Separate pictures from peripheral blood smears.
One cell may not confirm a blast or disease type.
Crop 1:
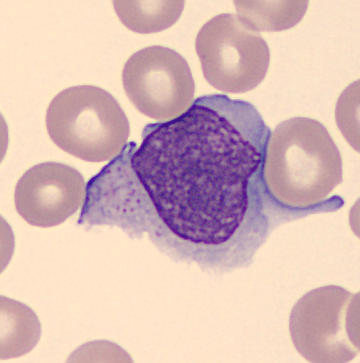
Hyperbasophilic/activated lymphocyte.
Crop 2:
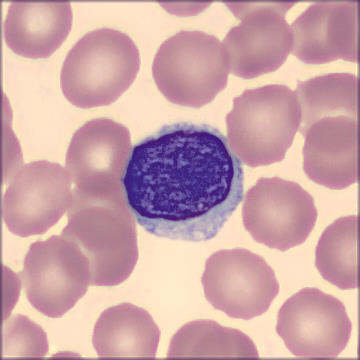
Chronic lymphocytic leukemia cell.
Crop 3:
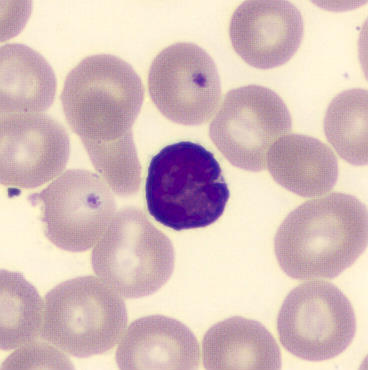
Follicular lymphoma cell.
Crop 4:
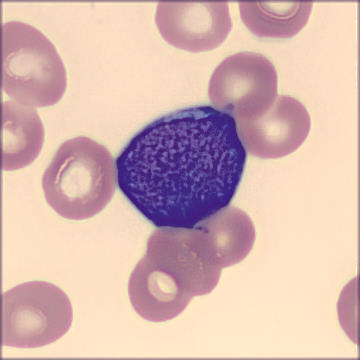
Undifferentiated blast.
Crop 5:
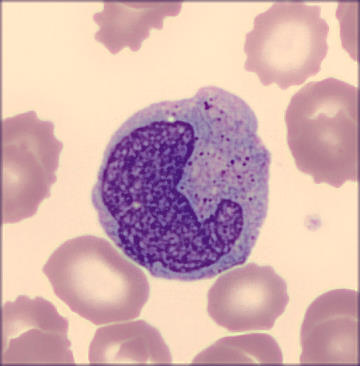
Monocyte.
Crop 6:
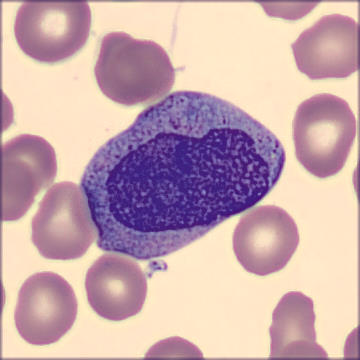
Acute promyelocytic leukemia (AML-M3) cell.